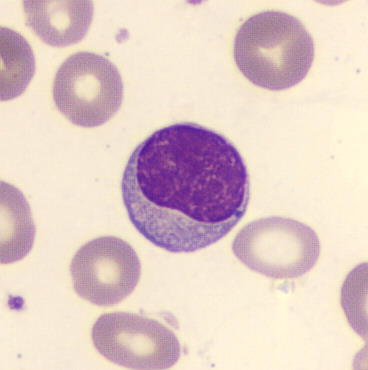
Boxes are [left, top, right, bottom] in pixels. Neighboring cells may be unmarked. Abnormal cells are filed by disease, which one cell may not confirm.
Peripheral blood smear.
[119, 119, 253, 256]: large granular lymphocyte or lymphocyte (labeled differently on repeated readings)